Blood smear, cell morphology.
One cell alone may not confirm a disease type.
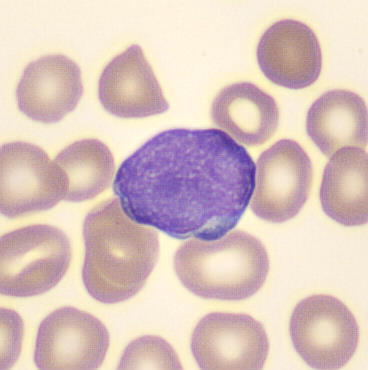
The cell is an undifferentiated blast.